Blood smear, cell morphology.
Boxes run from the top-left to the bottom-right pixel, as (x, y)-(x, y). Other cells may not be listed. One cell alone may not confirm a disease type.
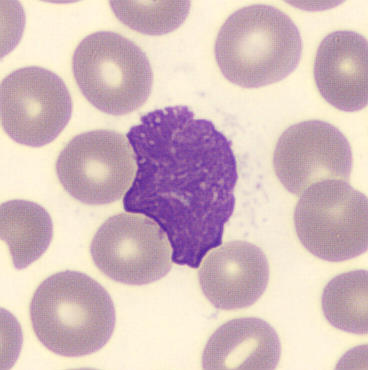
(121, 101)-(239, 268): lysed cell